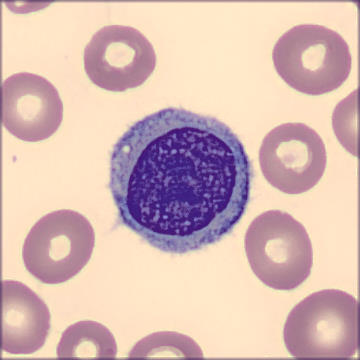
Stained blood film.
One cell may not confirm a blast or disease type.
Cell type: mantle cell lymphoma cell.